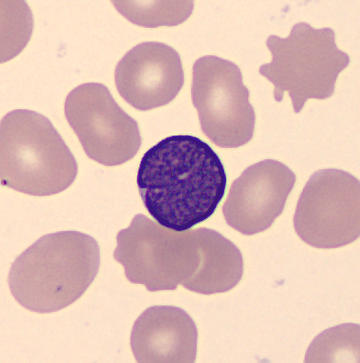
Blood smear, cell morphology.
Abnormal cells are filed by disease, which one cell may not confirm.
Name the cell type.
Follicular lymphoma cell.